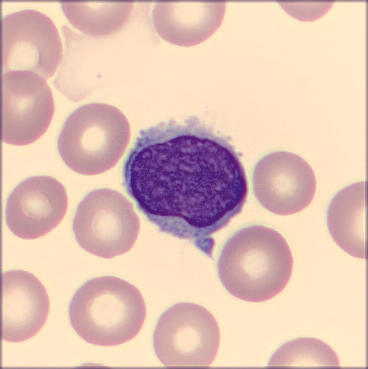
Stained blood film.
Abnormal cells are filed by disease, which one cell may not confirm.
Classified as a marginal zone lymphoma cell.